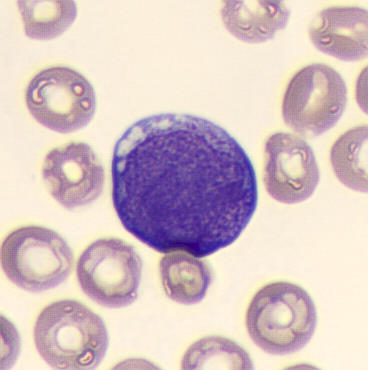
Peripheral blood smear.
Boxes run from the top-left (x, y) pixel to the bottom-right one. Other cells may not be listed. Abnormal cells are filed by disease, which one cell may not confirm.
(107, 105) to (261, 258): acute promyelocytic leukemia (AML-M3) cell